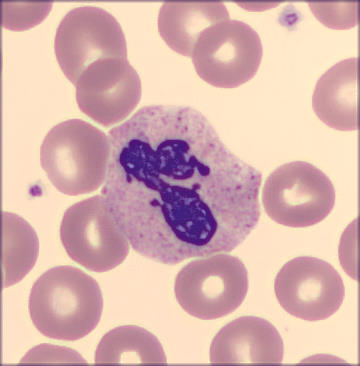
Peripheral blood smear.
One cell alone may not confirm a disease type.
Neutrophil.